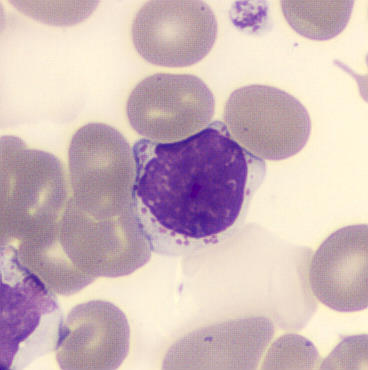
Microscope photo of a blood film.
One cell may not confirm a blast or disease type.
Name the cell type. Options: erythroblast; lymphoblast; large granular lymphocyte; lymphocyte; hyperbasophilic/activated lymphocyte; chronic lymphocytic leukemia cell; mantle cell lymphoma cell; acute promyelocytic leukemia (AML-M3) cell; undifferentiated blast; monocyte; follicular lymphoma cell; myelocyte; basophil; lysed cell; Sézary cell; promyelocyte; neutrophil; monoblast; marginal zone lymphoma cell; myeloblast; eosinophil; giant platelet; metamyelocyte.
The cell is a large granular lymphocyte.